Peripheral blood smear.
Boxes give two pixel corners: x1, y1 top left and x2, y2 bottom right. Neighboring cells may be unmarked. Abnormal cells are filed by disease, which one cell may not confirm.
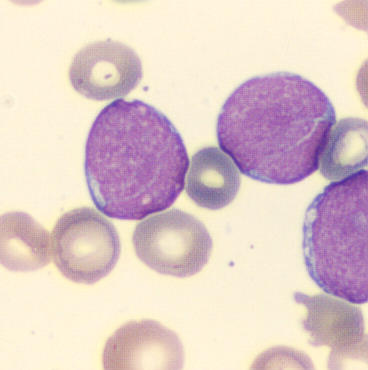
x1=79 y1=97 x2=190 y2=222: lymphoblast
x1=216 y1=67 x2=335 y2=185: lymphoblast
x1=301 y1=173 x2=362 y2=303: lymphoblast
3 cells are marked: lymphoblast (3).